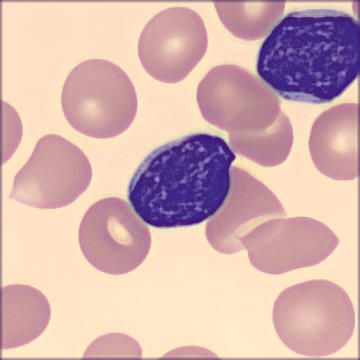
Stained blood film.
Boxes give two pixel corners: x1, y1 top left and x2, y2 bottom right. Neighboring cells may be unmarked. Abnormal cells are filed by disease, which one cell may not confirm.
Chronic lymphocytic leukemia cell: x1=126 y1=132 x2=235 y2=228
Chronic lymphocytic leukemia cell: x1=256 y1=4 x2=359 y2=105